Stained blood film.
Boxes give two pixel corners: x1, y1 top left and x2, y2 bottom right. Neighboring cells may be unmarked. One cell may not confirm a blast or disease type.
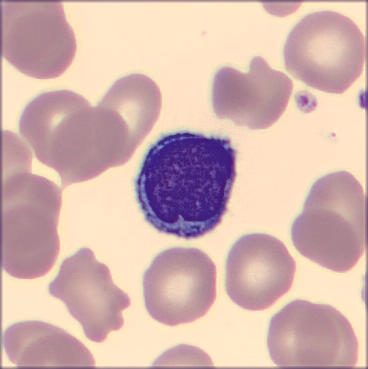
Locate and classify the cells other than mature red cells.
Lymphocyte: x1=133 y1=127 x2=238 y2=239